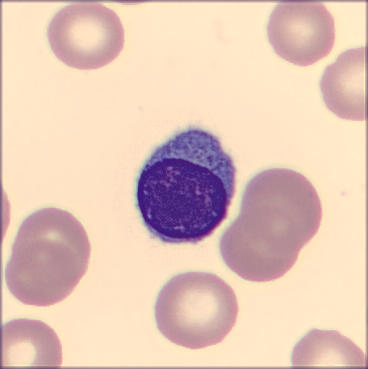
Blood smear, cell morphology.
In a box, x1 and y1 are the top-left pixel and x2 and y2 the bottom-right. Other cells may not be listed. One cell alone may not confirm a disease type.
x1=133 y1=124 x2=237 y2=245: chronic lymphocytic leukemia cell